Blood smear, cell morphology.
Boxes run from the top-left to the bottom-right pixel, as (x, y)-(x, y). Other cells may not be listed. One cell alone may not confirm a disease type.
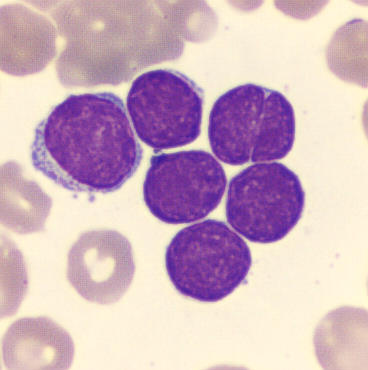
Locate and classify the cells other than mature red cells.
Follicular lymphoma cell: (31, 88)-(142, 195)
Follicular lymphoma cell: (125, 67)-(205, 149)
Follicular lymphoma cell: (141, 148)-(225, 224)
Follicular lymphoma cell: (143, 212)-(262, 294)
Follicular lymphoma cell: (205, 80)-(297, 163)
Follicular lymphoma cell: (224, 161)-(306, 243)
6 cells are marked: follicular lymphoma cell (6).